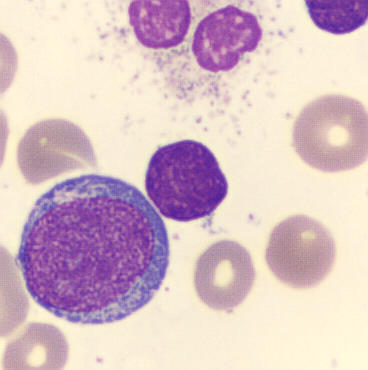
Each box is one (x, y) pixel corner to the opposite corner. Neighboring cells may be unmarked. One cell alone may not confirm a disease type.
Microscope photo of a blood film.
Promyelocyte: (1, 157) to (180, 311)
Follicular lymphoma cell: (142, 137) to (230, 221)